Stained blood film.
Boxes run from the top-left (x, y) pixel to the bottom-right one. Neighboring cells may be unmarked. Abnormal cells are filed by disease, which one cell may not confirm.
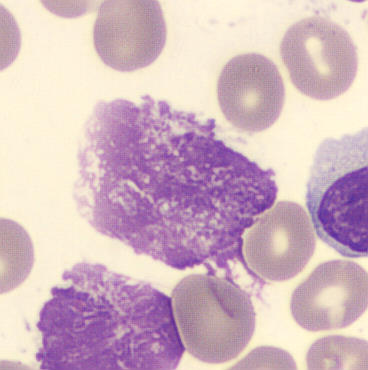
Lysed cell: (74, 94) to (276, 270)